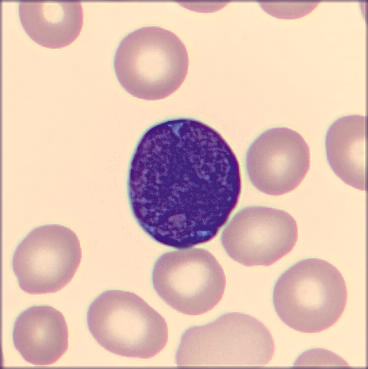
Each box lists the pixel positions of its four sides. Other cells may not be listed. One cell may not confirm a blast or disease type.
Stained blood film.
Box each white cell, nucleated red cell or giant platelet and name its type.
Lymphoblast: left=126, top=115, right=242, bottom=249